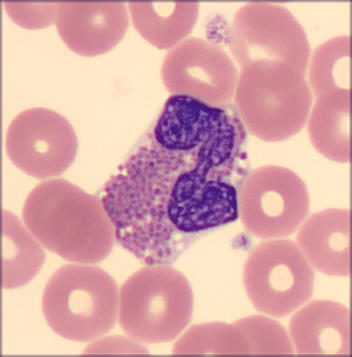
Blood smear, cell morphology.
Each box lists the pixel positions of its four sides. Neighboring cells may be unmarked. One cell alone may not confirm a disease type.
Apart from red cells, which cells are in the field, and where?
Eosinophil: left=98, top=94, right=251, bottom=267